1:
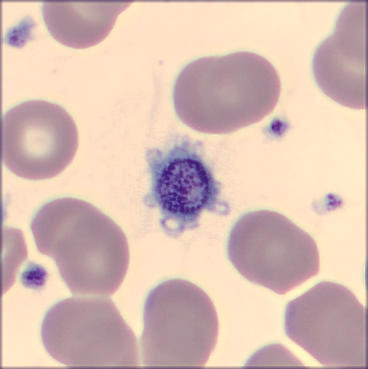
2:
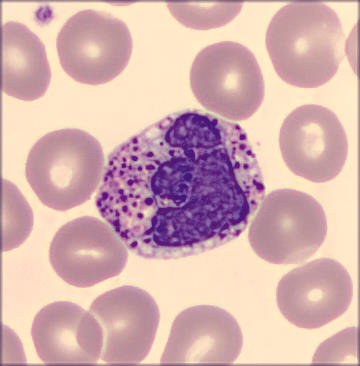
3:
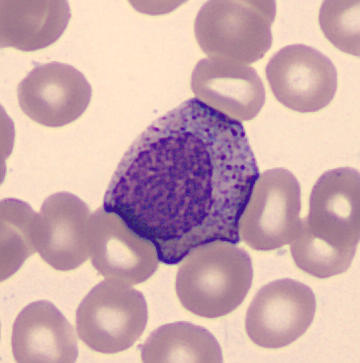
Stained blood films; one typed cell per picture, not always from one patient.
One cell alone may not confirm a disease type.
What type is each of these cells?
1: giant platelet
2: basophil
3: promyelocyte